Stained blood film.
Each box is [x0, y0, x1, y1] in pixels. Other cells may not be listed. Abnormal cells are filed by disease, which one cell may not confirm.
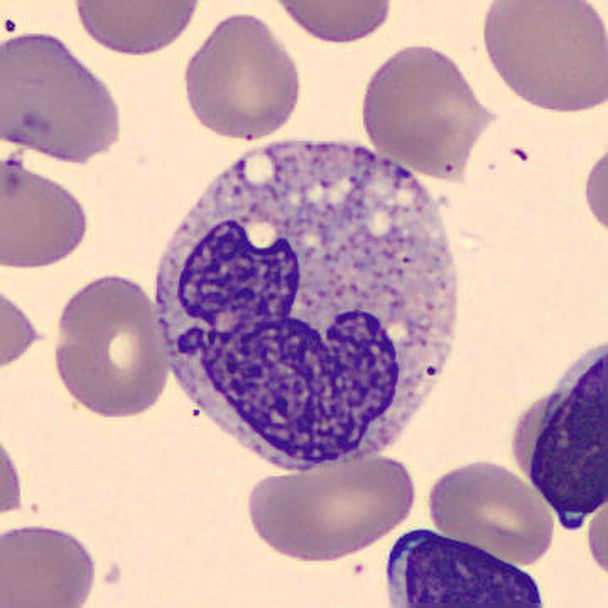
[152, 144, 416, 448]: monocyte